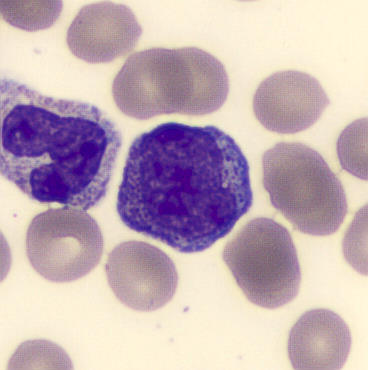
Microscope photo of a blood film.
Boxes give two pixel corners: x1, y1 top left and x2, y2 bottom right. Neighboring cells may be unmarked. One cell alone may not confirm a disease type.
Neutrophil: x1=0 y1=72 x2=122 y2=211
Promyelocyte: x1=116 y1=121 x2=257 y2=257